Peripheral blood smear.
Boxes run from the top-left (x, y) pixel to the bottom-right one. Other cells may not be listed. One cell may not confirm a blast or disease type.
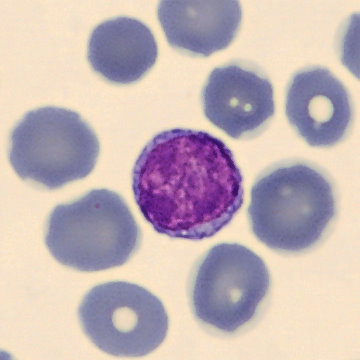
Chronic lymphocytic leukemia cell: (130, 124) to (246, 243)